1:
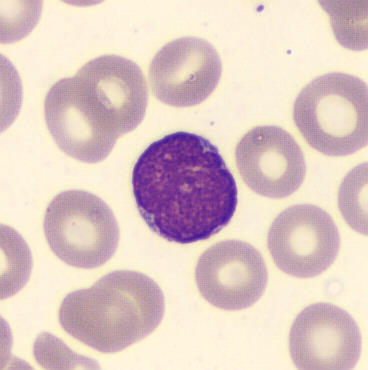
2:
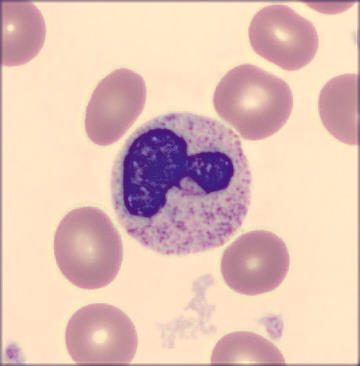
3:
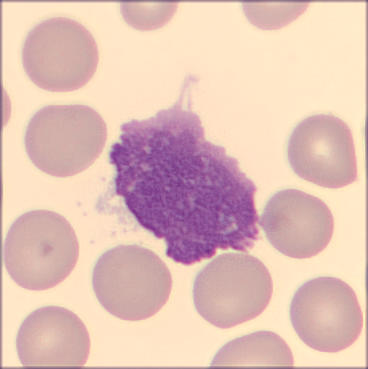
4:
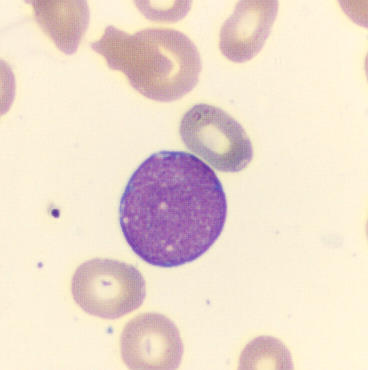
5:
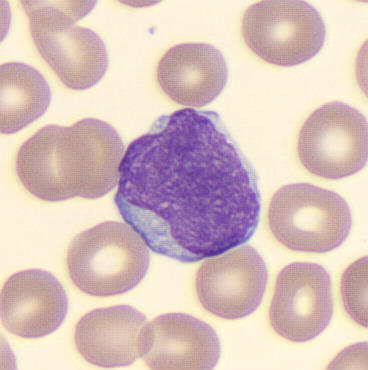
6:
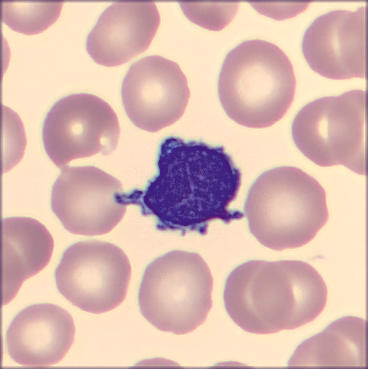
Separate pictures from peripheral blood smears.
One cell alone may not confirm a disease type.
1: mantle cell lymphoma cell
2: neutrophil
3: lysed cell
4: lymphoblast
5: mantle cell lymphoma cell
6: lymphocyte